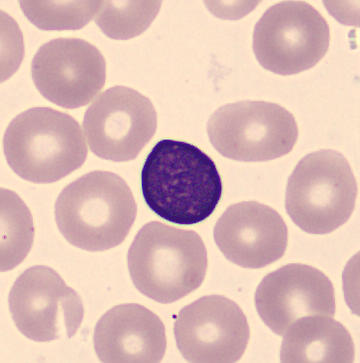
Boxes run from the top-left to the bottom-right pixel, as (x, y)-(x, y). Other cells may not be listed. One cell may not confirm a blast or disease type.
Peripheral blood smear.
(140, 137)-(221, 224): follicular lymphoma cell